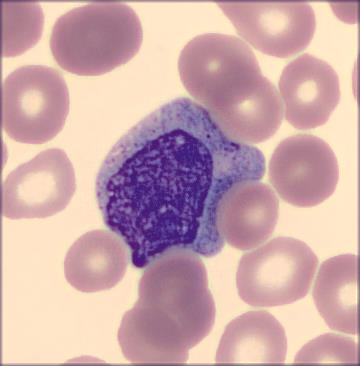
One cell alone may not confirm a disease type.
Peripheral blood smear.
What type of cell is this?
Myelocyte.